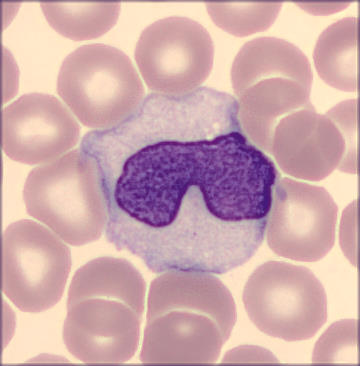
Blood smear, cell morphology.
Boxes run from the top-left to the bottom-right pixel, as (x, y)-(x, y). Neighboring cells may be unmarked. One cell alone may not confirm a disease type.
Monocyte: (81, 84)-(276, 277)